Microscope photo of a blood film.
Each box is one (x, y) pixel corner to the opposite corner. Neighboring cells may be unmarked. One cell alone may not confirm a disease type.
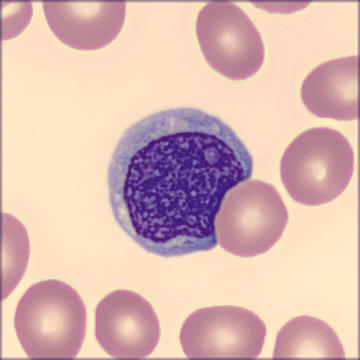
Undifferentiated blast: (104, 105) to (251, 259)